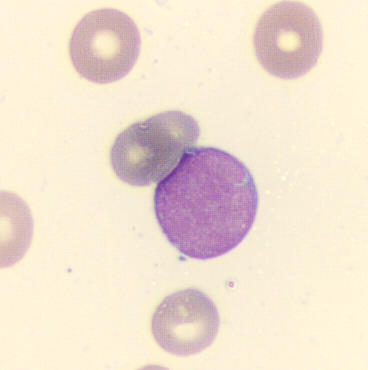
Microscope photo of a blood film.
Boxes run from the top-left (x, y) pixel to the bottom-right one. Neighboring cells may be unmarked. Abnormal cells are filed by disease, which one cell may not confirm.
Lymphoblast: (151, 143) to (261, 261)